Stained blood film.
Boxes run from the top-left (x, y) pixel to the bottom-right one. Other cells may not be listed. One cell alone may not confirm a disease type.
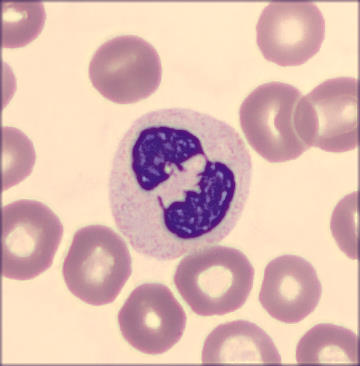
Neutrophil: (106, 105) to (251, 259)